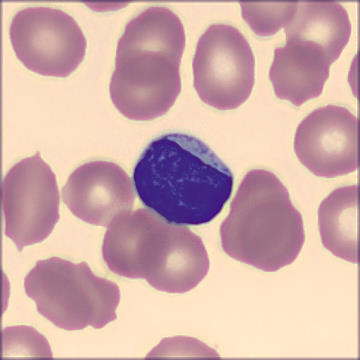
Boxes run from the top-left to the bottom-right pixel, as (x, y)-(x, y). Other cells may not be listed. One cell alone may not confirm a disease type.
Stained blood film.
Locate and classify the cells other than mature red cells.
Chronic lymphocytic leukemia cell: (131, 129)-(234, 225)